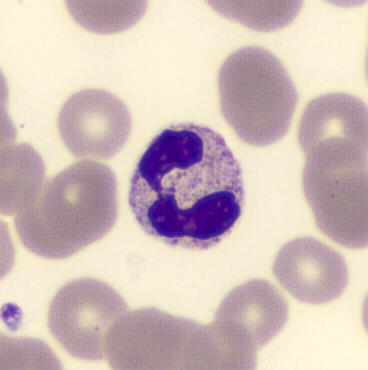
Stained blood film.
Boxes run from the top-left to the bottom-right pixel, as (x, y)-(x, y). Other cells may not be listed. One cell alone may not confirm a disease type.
(127, 119)-(246, 252): neutrophil